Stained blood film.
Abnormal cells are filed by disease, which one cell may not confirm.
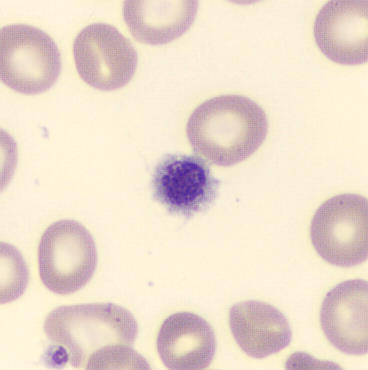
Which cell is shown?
The cell is a giant platelet.